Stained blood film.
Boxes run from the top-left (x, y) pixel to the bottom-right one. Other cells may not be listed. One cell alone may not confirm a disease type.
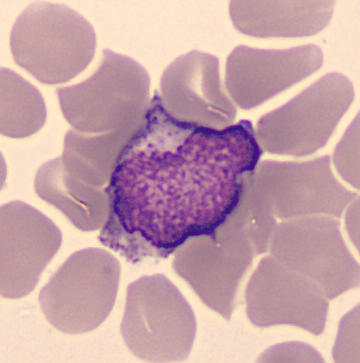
(77, 101) to (260, 261): myelocyte